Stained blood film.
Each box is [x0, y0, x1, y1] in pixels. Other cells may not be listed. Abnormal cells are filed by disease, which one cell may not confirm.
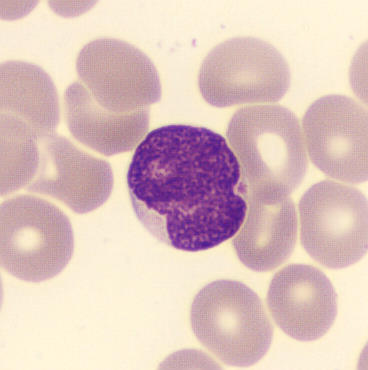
[125, 121, 247, 252]: myeloblast